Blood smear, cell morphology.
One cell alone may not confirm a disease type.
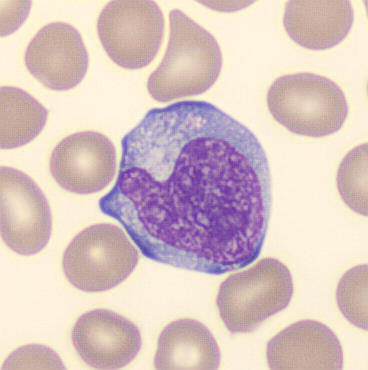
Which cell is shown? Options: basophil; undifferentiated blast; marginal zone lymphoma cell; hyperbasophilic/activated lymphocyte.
Hyperbasophilic/activated lymphocyte.